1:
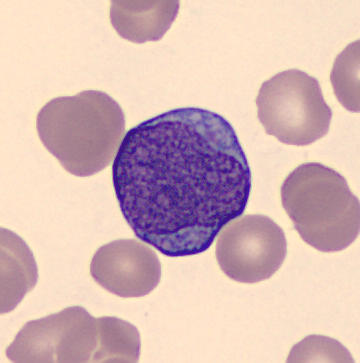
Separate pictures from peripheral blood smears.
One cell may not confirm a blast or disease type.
Myeloblast.
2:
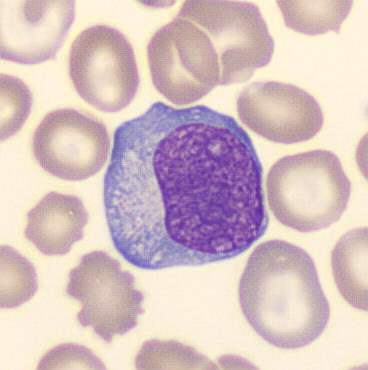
Hyperbasophilic/activated lymphocyte.